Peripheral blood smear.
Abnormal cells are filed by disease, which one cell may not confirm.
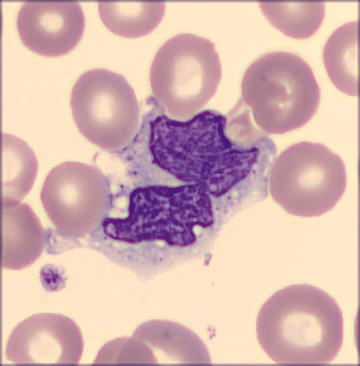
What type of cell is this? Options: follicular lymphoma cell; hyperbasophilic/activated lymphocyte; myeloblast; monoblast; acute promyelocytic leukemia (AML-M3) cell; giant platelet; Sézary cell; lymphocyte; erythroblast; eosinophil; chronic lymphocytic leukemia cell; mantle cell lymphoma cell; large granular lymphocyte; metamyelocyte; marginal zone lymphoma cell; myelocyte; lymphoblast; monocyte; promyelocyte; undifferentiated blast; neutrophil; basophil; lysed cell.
The cell is a monocyte.